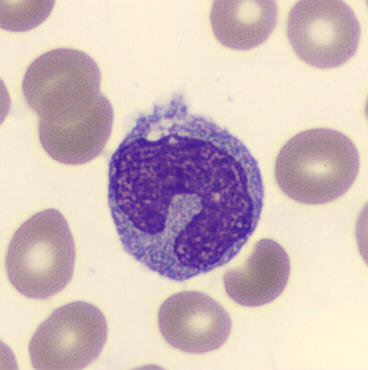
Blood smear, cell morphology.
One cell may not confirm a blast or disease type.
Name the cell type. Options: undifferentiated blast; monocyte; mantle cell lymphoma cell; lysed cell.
The cell is a monocyte.